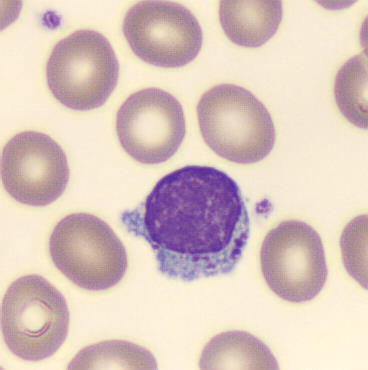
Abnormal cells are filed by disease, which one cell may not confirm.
Blood smear, cell morphology.
Cell type: large granular lymphocyte.